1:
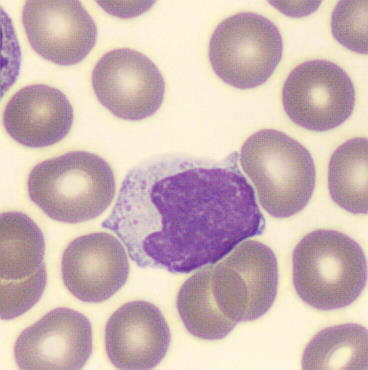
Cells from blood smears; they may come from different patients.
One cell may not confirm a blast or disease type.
Large granular lymphocyte.
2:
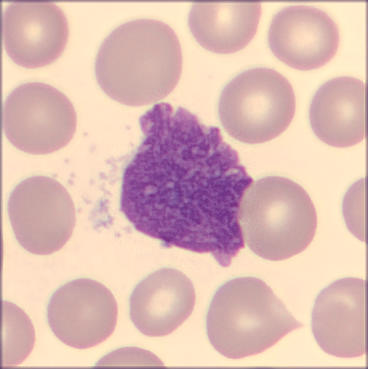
Lysed cell.
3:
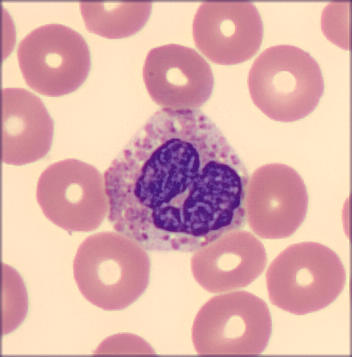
Eosinophil.
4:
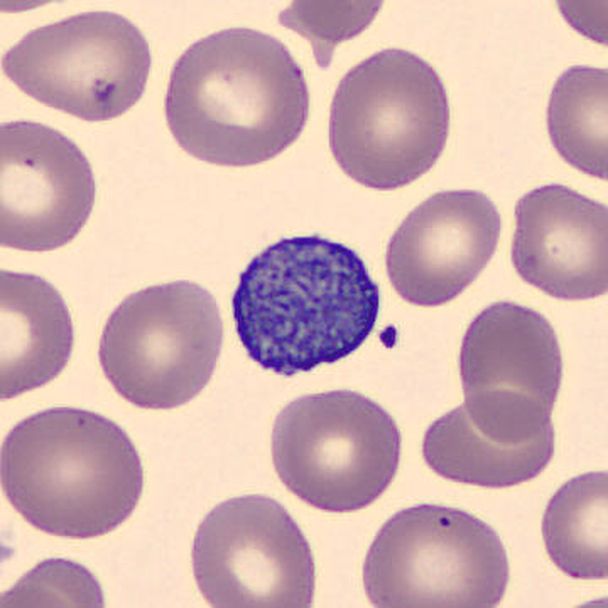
Giant platelet.
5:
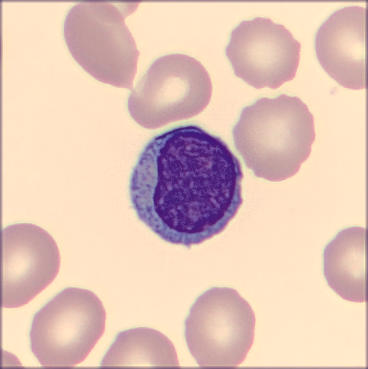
Chronic lymphocytic leukemia cell.
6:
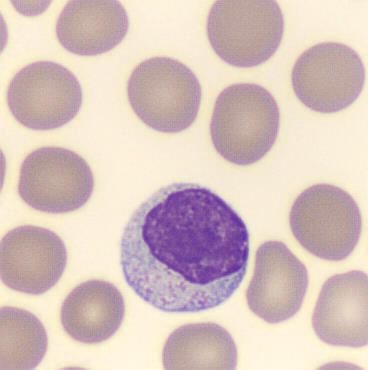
Large granular lymphocyte.